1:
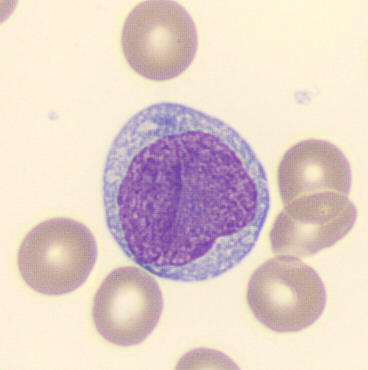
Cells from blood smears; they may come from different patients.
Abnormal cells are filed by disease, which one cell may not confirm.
Monoblast.
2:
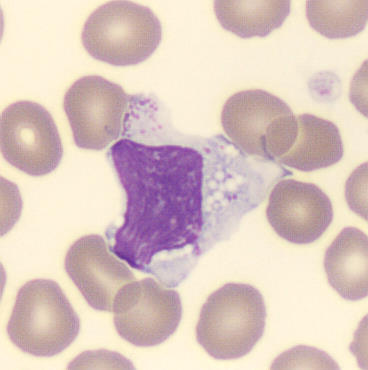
Large granular lymphocyte.